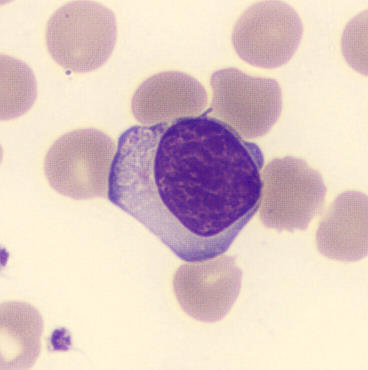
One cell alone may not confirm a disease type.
Microscope photo of a blood film.
Cell type: hyperbasophilic/activated lymphocyte.